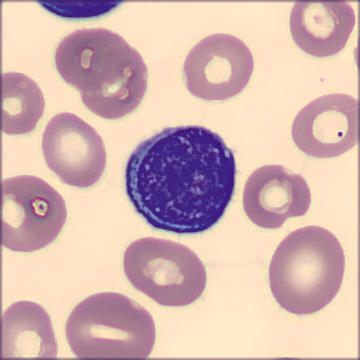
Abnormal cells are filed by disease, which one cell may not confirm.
Stained blood film.
Lymphocyte.